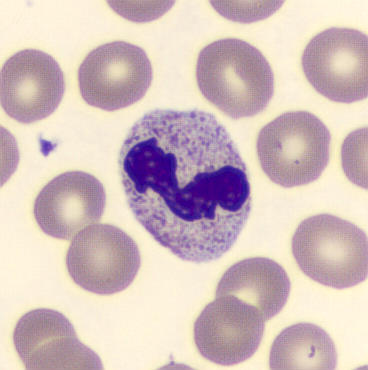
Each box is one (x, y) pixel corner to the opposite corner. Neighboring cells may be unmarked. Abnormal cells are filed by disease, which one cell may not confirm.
Stained blood film.
Neutrophil: (117, 106) to (256, 265)